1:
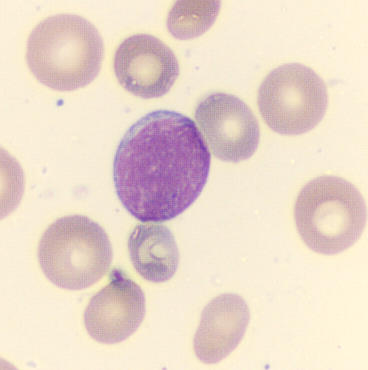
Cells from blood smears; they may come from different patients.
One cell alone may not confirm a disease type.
Lymphoblast.
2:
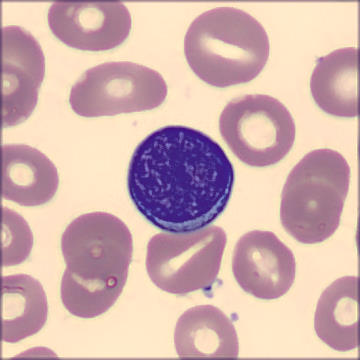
Lymphocyte.
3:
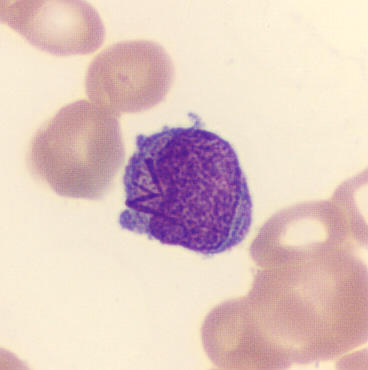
Acute promyelocytic leukemia (AML-M3) cell.
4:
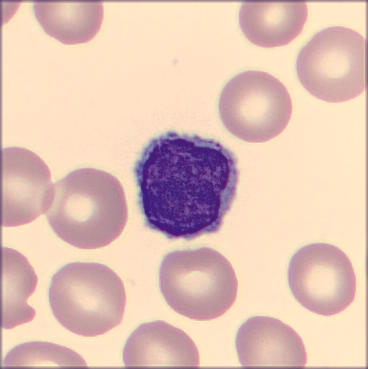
Follicular lymphoma cell.
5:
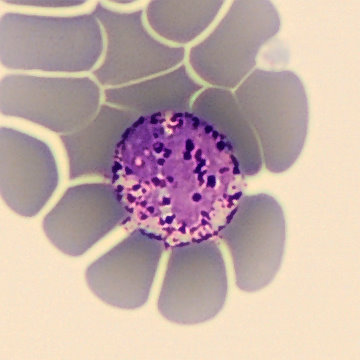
Basophil.
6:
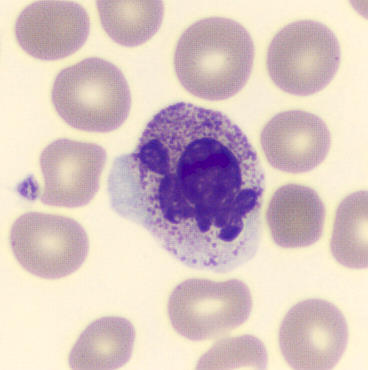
Neutrophil.